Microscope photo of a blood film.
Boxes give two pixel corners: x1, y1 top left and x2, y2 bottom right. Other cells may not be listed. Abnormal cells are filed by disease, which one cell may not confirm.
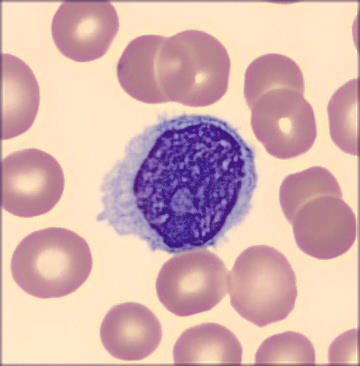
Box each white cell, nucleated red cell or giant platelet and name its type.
Marginal zone lymphoma cell: x1=97 y1=112 x2=258 y2=257